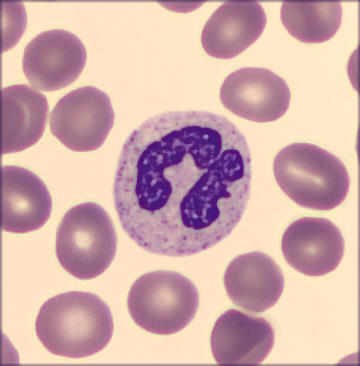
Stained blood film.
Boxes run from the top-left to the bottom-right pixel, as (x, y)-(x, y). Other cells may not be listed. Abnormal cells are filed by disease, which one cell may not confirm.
(111, 106)-(254, 258): neutrophil